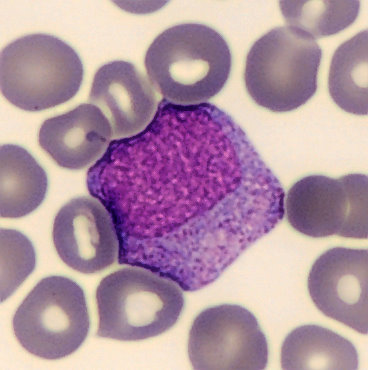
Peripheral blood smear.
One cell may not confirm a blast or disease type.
Promyelocyte.